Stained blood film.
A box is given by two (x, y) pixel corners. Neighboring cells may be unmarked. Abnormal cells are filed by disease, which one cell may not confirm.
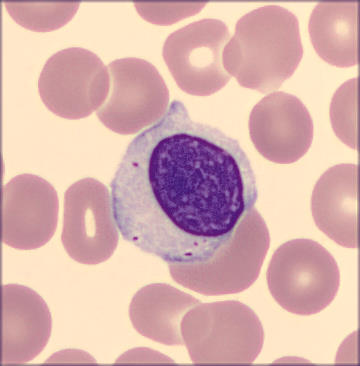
Large granular lymphocyte: (110, 101)-(264, 292)